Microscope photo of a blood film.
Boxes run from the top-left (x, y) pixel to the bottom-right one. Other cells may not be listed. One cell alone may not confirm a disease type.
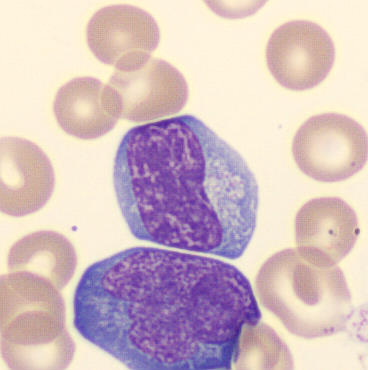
Hyperbasophilic/activated lymphocyte: (72, 241) to (261, 370)
Hyperbasophilic/activated lymphocyte: (109, 109) to (262, 265)